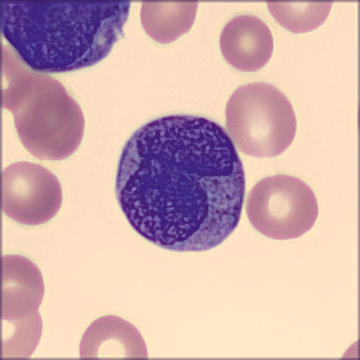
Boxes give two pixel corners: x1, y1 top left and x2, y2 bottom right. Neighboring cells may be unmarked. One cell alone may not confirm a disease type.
Stained blood film.
x1=0 y1=0 x2=140 y2=77: acute promyelocytic leukemia (AML-M3) cell
x1=112 y1=112 x2=248 y2=255: acute promyelocytic leukemia (AML-M3) cell